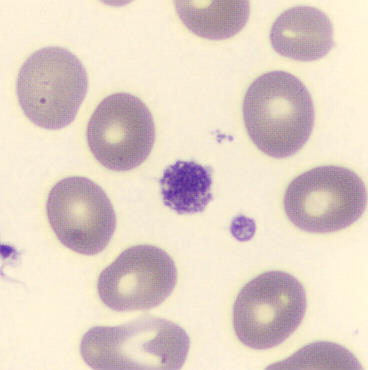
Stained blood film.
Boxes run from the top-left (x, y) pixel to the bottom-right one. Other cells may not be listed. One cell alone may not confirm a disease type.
(143, 157) to (223, 217): giant platelet